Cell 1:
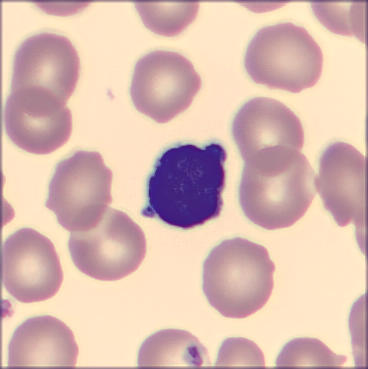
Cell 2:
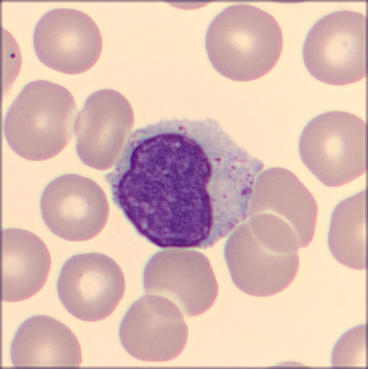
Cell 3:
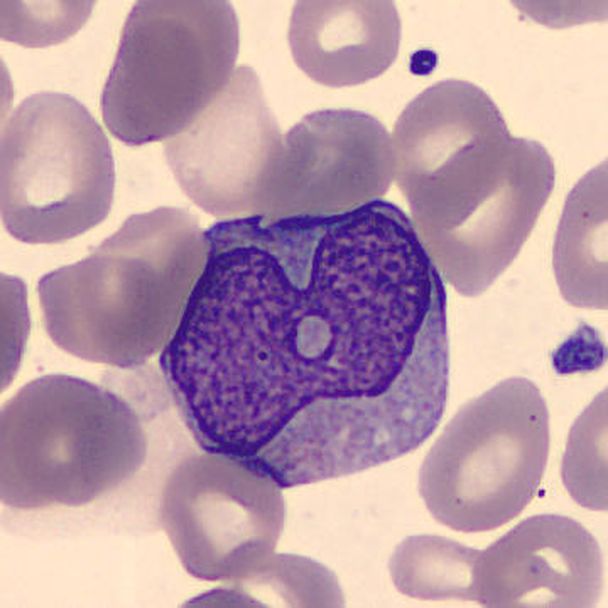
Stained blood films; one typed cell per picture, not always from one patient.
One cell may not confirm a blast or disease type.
Cell 1: lymphocyte
Cell 2: chronic lymphocytic leukemia cell
Cell 3: myeloblast